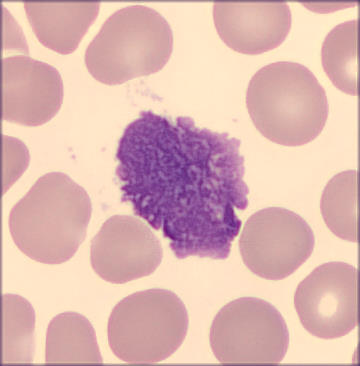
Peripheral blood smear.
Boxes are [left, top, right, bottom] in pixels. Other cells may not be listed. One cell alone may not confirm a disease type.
Lysed cell: [113, 110, 249, 261]